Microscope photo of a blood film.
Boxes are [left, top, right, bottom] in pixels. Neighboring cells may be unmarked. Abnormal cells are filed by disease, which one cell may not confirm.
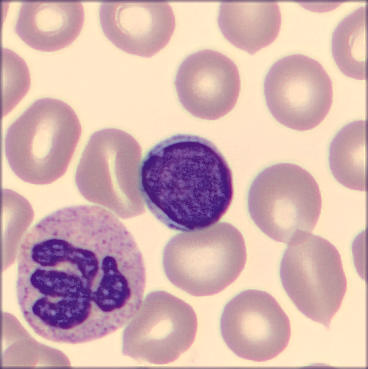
[18, 181, 144, 333]: neutrophil
[139, 133, 232, 231]: chronic lymphocytic leukemia cell